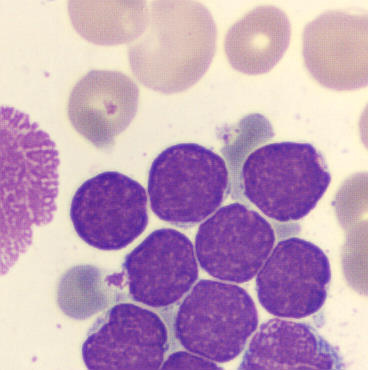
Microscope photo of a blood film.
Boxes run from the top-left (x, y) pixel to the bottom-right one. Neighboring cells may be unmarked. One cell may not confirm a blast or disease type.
(69, 169) to (149, 252): follicular lymphoma cell
(78, 294) to (160, 370): follicular lymphoma cell
(147, 139) to (228, 224): follicular lymphoma cell
(168, 279) to (255, 354): follicular lymphoma cell
(195, 204) to (273, 282): follicular lymphoma cell
(240, 138) to (332, 220): follicular lymphoma cell
(262, 246) to (347, 321): follicular lymphoma cell
7 cells are marked: follicular lymphoma cell (7).